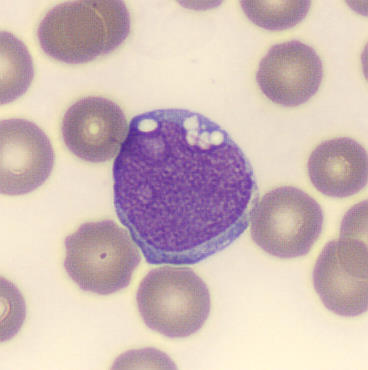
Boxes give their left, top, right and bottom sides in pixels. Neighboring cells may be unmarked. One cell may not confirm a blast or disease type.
Stained blood film.
Undifferentiated blast: left=109, top=106, right=260, bottom=266